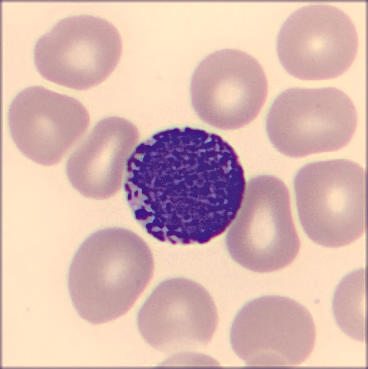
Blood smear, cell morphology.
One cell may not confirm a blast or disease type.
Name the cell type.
Basophil.